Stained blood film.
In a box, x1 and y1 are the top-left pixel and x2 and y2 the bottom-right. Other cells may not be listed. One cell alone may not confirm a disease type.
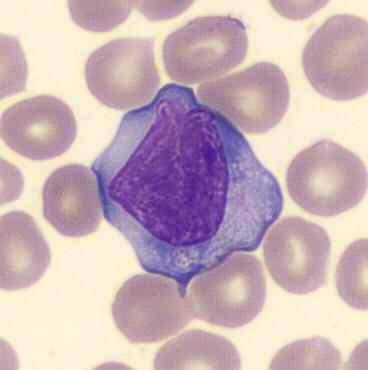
Hyperbasophilic/activated lymphocyte: x1=88 y1=80 x2=284 y2=286